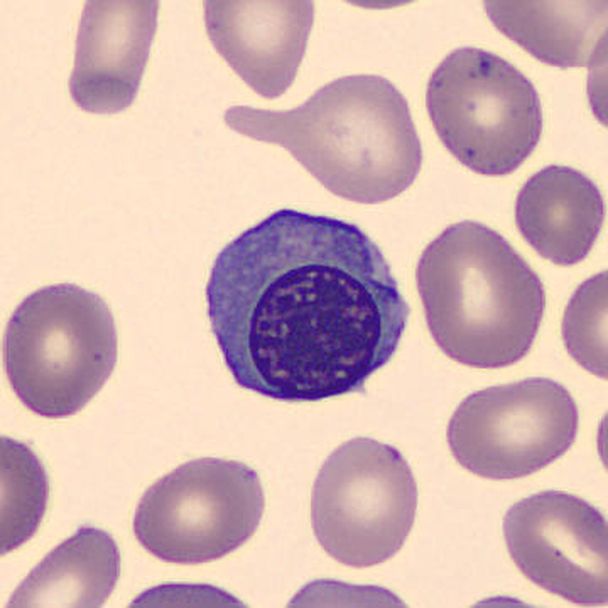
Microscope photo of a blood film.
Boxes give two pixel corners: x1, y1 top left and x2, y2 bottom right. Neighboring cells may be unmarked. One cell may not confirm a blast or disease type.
x1=203 y1=206 x2=410 y2=406: erythroblast